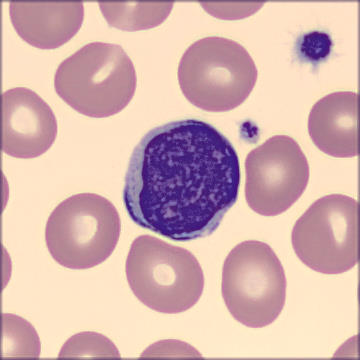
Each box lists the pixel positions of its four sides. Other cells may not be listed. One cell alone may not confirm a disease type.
Blood smear, cell morphology.
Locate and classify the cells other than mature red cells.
Chronic lymphocytic leukemia cell: left=123, top=117, right=242, bottom=241